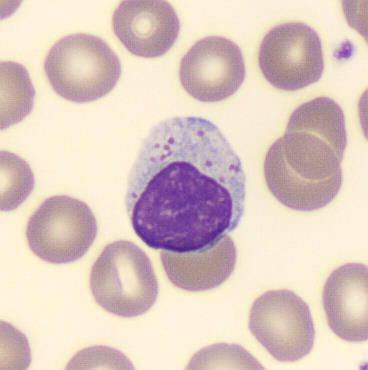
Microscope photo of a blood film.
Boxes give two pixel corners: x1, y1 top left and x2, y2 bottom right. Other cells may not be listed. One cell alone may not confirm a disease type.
x1=124 y1=115 x2=249 y2=262: large granular lymphocyte